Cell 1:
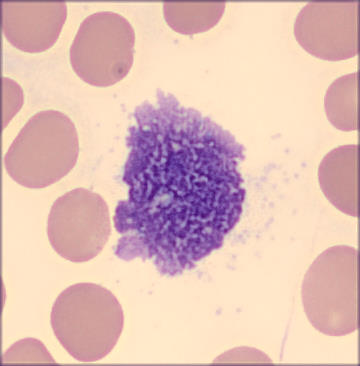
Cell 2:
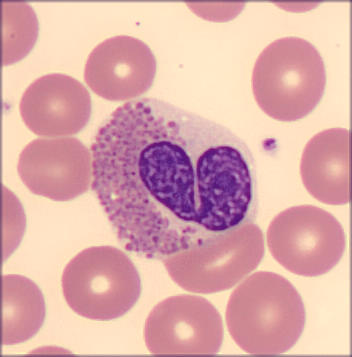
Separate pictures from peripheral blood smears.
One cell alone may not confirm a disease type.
Cell 1: lysed cell
Cell 2: eosinophil